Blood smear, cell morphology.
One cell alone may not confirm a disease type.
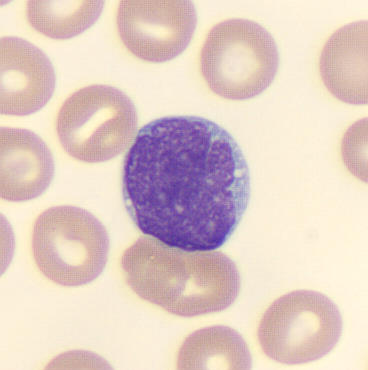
Lymphoblast.